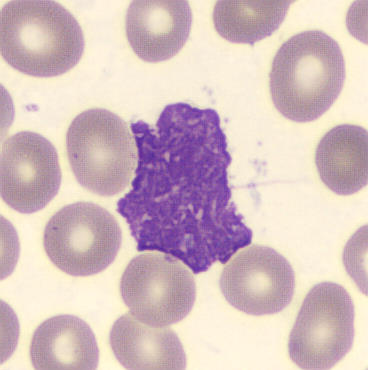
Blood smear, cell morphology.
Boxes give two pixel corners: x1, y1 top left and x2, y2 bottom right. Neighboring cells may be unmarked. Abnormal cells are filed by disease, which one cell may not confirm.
x1=114 y1=101 x2=256 y2=275: lysed cell